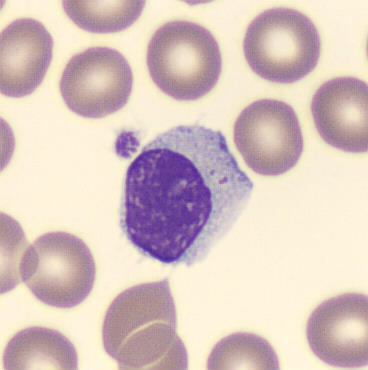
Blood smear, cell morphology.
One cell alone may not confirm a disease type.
Large granular lymphocyte.